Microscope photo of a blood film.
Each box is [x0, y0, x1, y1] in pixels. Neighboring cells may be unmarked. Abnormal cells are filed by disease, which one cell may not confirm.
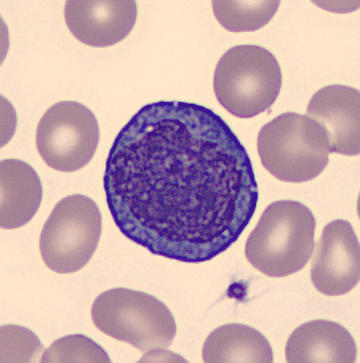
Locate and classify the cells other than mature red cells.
Hyperbasophilic/activated lymphocyte: [101, 98, 257, 266]